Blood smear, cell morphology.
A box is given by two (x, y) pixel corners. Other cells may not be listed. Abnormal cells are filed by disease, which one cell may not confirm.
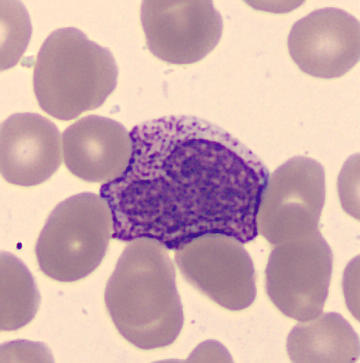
(96, 114)-(269, 256): metamyelocyte